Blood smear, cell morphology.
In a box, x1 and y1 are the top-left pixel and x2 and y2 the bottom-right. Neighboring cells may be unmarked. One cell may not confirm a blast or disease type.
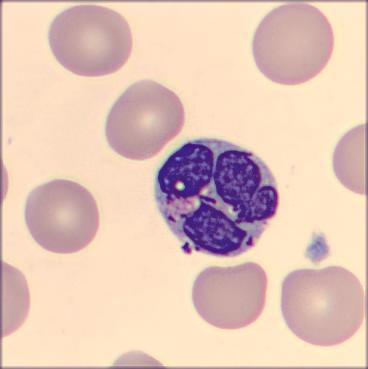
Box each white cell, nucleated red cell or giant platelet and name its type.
Basophil: x1=152 y1=134 x2=279 y2=260